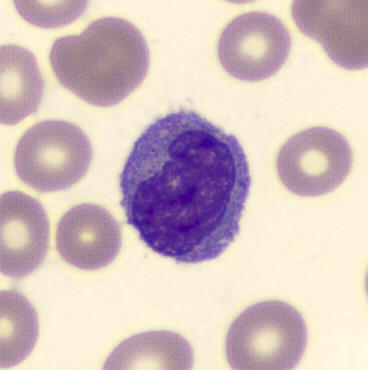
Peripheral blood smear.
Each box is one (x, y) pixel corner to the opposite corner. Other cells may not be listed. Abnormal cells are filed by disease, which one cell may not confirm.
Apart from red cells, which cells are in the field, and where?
Monocyte: (115, 108) to (255, 266)